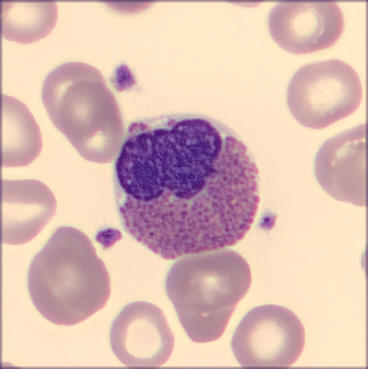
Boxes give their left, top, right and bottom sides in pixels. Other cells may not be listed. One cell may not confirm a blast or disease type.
Blood smear, cell morphology.
Eosinophil: left=112, top=112, right=260, bottom=261